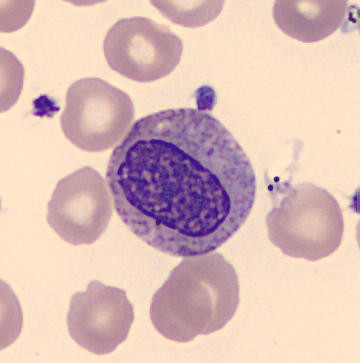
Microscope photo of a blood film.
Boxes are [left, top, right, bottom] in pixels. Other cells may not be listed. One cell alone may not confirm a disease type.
Myelocyte: [104, 108, 257, 258]